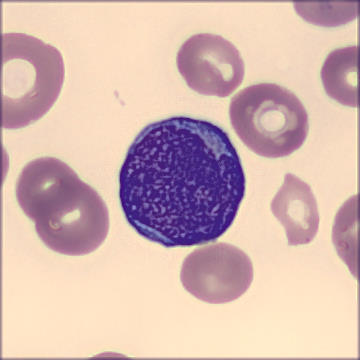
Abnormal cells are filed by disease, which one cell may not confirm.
Stained blood film.
Classified as an undifferentiated blast.